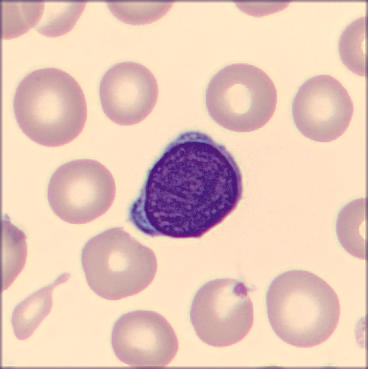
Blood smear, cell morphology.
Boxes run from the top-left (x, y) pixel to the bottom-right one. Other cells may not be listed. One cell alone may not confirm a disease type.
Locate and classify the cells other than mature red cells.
Sézary cell: (128, 129) to (243, 240)